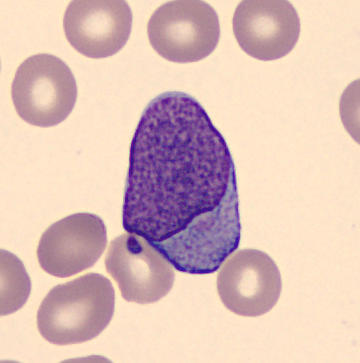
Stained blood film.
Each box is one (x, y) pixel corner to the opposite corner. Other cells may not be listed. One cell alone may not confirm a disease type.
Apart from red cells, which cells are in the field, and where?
Myeloblast: (119, 89) to (241, 277)